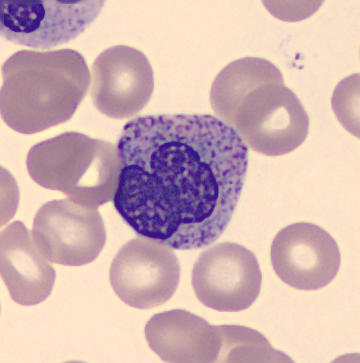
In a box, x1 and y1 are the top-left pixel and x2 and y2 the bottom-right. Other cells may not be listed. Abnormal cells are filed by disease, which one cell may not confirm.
Peripheral blood smear.
x1=111 y1=110 x2=250 y2=251: metamyelocyte